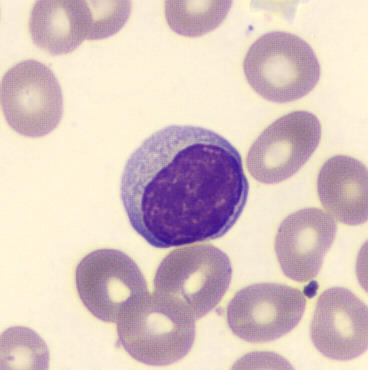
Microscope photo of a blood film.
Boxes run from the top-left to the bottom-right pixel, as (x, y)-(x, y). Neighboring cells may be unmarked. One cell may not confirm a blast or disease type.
Lymphocyte: (119, 122)-(251, 250)